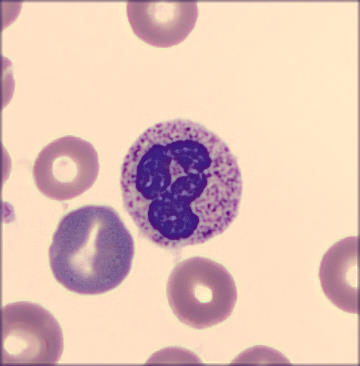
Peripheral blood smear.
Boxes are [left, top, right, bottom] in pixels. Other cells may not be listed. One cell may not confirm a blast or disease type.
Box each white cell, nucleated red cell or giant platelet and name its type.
Neutrophil: [118, 116, 243, 249]